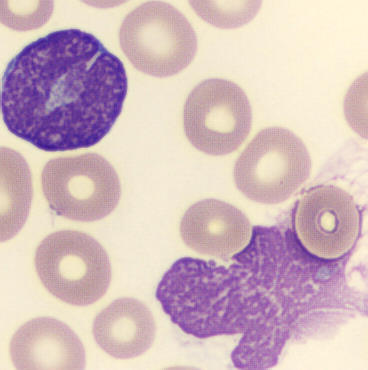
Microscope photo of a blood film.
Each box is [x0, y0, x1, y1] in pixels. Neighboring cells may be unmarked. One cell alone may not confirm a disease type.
Mantle cell lymphoma cell: [0, 26, 131, 153]
Lysed cell: [154, 218, 355, 369]